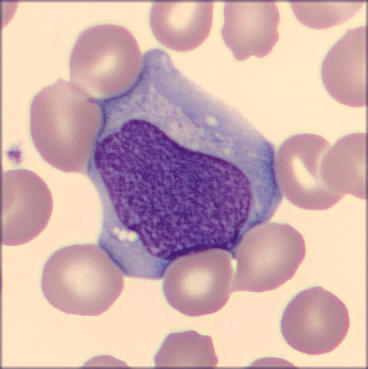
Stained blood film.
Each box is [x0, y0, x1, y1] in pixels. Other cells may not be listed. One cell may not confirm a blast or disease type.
[87, 49, 276, 279]: hyperbasophilic/activated lymphocyte